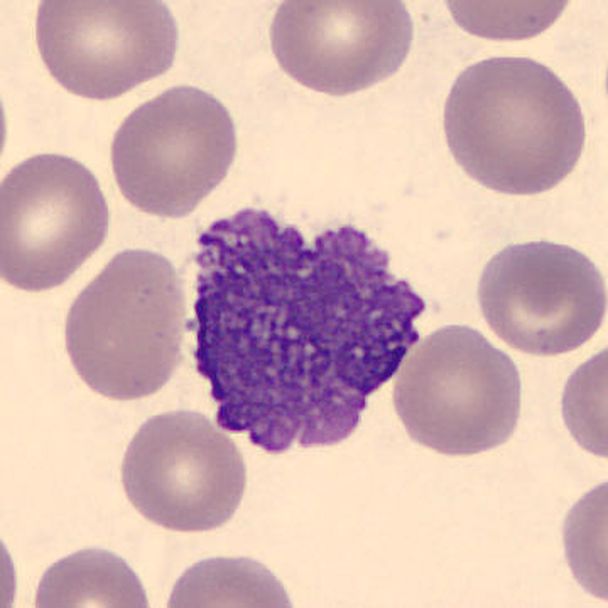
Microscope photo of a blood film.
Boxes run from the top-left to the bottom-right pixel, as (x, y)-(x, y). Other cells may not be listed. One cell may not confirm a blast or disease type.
Lysed cell: (186, 203)-(423, 454)